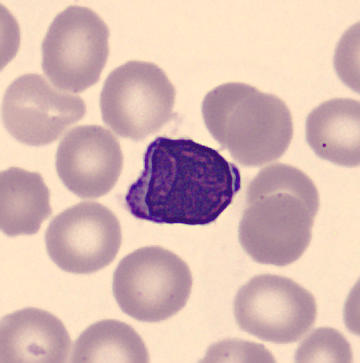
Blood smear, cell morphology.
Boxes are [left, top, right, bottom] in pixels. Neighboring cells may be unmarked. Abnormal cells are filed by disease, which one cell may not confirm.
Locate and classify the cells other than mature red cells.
Sézary cell: [124, 133, 239, 226]